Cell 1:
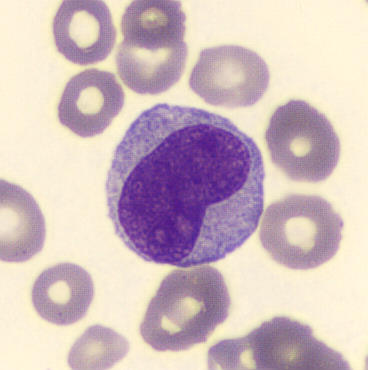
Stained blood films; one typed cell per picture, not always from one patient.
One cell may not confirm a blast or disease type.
Monoblast.
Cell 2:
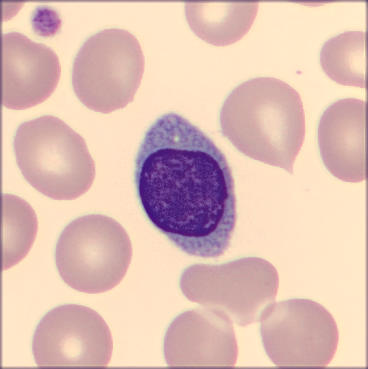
Lymphocyte.
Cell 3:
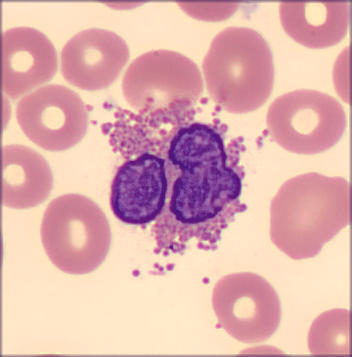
Eosinophil.